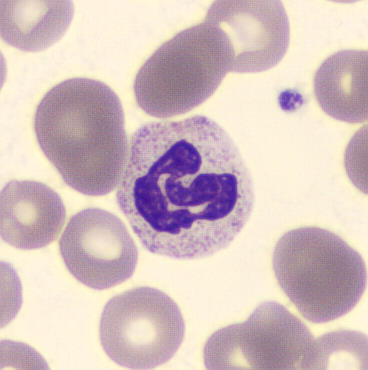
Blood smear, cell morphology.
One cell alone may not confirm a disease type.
Cell type: neutrophil.